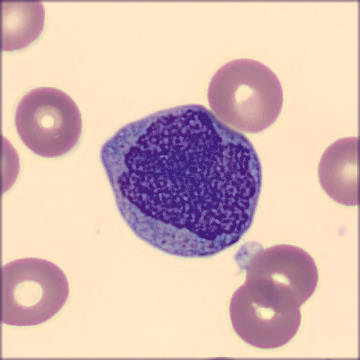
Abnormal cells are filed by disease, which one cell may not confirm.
Microscope photo of a blood film.
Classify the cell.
Acute promyelocytic leukemia (AML-M3) cell.